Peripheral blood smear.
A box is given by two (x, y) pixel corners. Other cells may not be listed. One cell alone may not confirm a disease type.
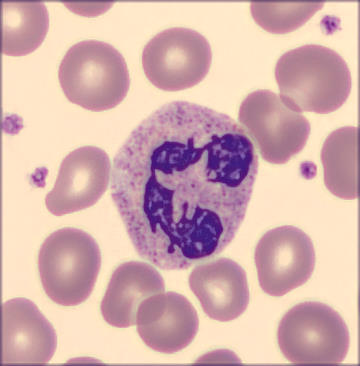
Neutrophil: (109, 99)-(259, 272)